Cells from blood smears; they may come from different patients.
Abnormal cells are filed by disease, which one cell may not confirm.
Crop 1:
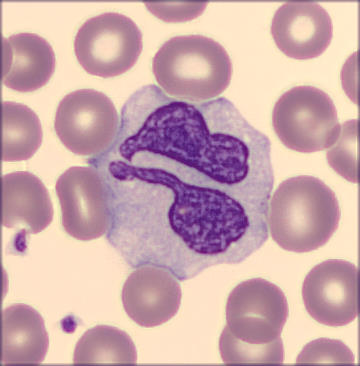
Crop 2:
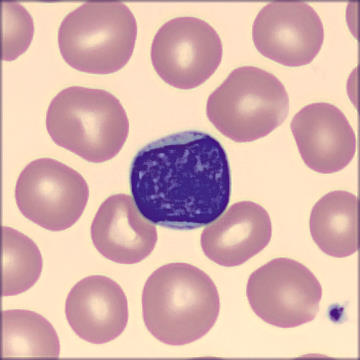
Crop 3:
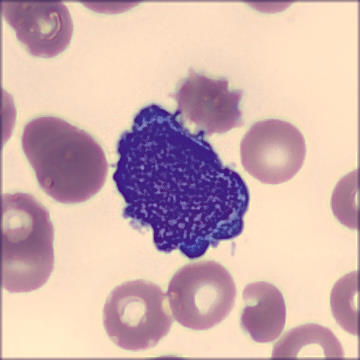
Crop 1: monocyte
Crop 2: chronic lymphocytic leukemia cell
Crop 3: undifferentiated blast